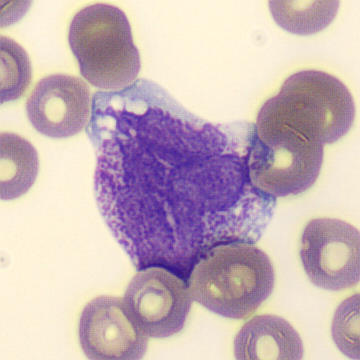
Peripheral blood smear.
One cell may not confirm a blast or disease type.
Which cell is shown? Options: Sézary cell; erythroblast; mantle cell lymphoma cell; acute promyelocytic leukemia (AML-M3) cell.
The cell is an acute promyelocytic leukemia (AML-M3) cell.